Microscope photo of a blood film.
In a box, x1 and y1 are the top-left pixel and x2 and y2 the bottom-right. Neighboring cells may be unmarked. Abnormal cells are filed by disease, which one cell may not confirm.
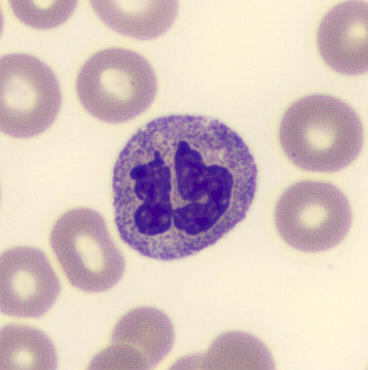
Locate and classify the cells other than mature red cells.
Neutrophil: x1=109 y1=110 x2=261 y2=264